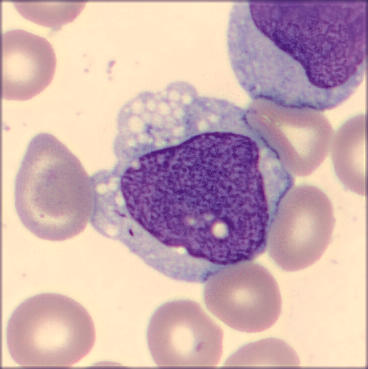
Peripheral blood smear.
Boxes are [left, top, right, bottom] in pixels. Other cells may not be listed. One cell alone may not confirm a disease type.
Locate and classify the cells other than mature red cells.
Monoblast: [88, 86, 289, 283]
Monoblast: [221, 3, 354, 119]